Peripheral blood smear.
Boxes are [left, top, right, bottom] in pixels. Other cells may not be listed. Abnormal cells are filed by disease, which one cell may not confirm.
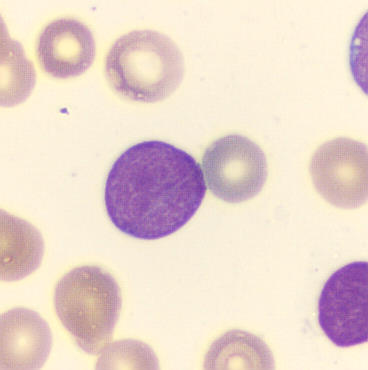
Lymphoblast: [101, 136, 205, 243]